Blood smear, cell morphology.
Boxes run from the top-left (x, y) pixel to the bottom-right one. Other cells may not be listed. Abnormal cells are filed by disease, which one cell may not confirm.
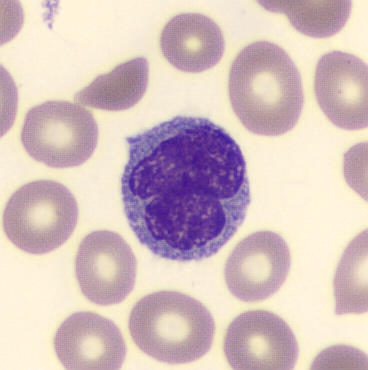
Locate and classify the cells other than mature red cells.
Monocyte: (116, 113) to (255, 265)